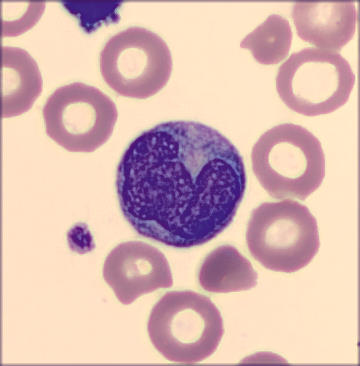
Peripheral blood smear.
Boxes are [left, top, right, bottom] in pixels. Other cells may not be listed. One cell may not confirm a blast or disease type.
Monocyte: [113, 118, 248, 249]